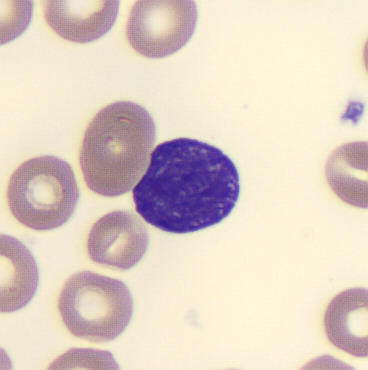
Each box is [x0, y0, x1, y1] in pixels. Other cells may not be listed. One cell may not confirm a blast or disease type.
Stained blood film.
[132, 134, 243, 236]: lymphoblast